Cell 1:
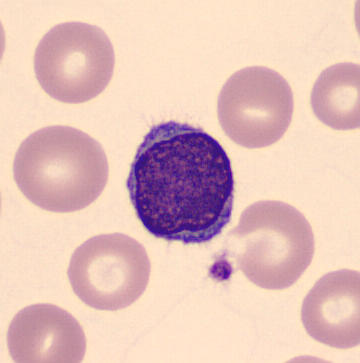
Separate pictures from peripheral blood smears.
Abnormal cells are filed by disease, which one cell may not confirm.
Marginal zone lymphoma cell.
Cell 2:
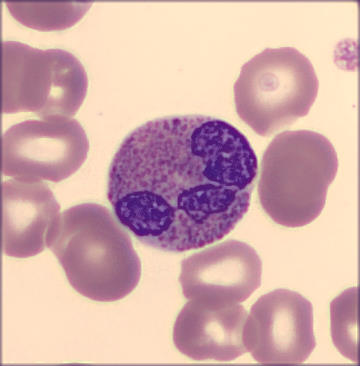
Eosinophil.
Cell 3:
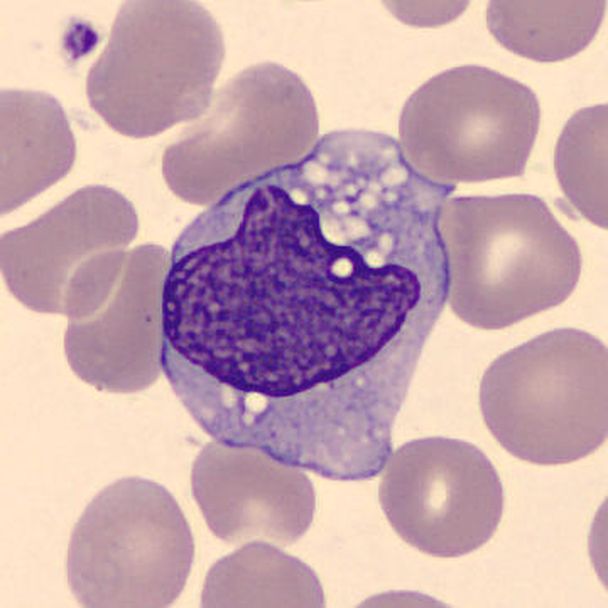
Monocyte.
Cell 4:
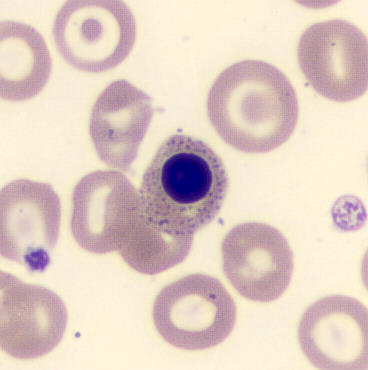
Erythroblast.